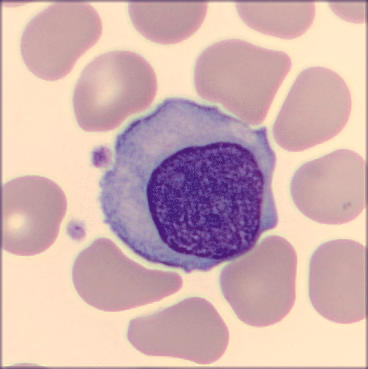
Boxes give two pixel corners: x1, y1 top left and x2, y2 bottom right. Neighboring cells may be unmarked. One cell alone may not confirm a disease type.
Stained blood film.
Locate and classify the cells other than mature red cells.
Hyperbasophilic/activated lymphocyte: x1=97 y1=97 x2=277 y2=275